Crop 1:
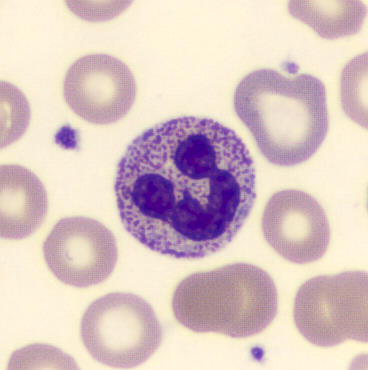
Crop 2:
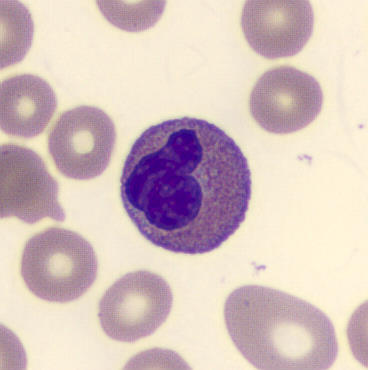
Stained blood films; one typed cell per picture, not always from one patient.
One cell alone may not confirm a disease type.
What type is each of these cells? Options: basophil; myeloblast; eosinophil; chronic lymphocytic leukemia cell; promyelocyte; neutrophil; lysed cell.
Crop 1: neutrophil
Crop 2: eosinophil